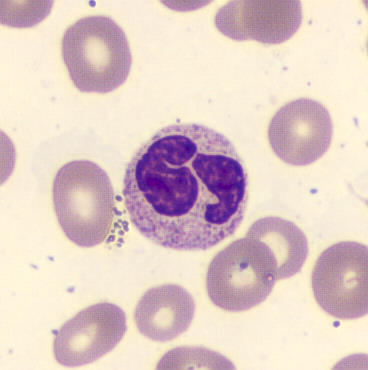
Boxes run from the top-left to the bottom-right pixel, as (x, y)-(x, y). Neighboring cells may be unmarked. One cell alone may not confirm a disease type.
Blood smear, cell morphology.
(121, 120)-(252, 254): neutrophil